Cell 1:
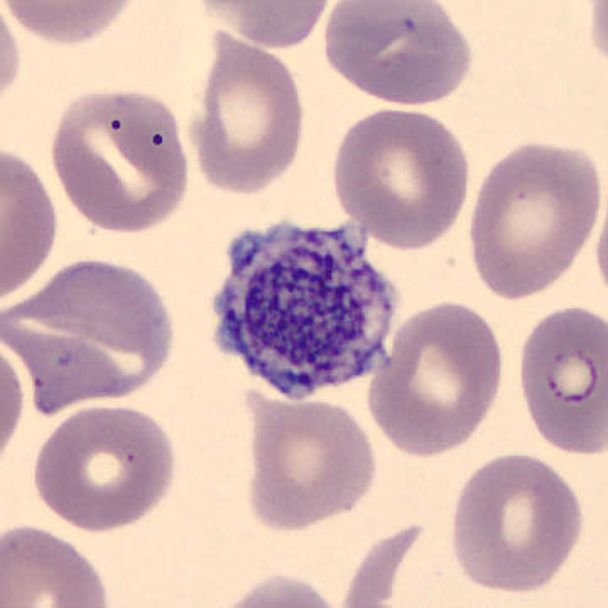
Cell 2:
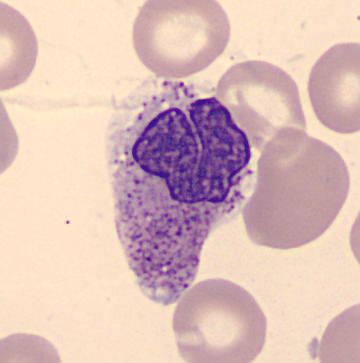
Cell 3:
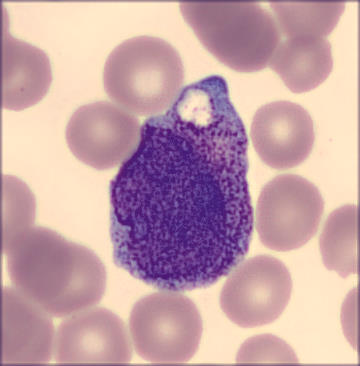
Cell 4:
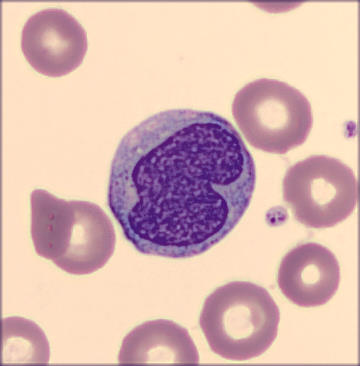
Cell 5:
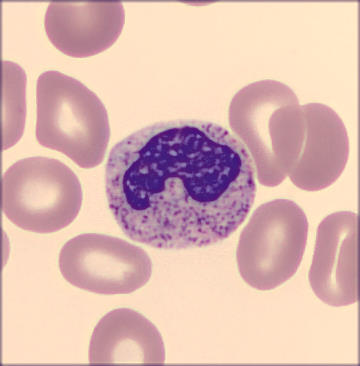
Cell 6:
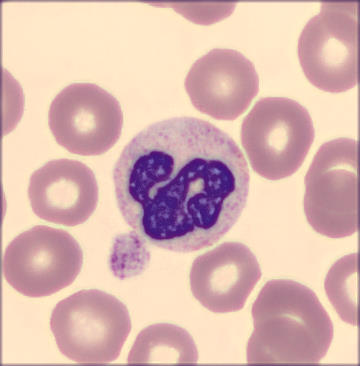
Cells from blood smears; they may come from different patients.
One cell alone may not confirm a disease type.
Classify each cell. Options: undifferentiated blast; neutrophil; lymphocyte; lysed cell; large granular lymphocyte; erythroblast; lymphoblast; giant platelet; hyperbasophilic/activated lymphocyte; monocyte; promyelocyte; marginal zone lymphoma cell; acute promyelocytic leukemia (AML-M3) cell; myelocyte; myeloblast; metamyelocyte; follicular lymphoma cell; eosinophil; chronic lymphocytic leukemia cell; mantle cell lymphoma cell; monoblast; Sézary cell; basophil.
Cell 1: giant platelet
Cell 2: metamyelocyte
Cell 3: acute promyelocytic leukemia (AML-M3) cell
Cell 4: monocyte
Cell 5: neutrophil
Cell 6: neutrophil